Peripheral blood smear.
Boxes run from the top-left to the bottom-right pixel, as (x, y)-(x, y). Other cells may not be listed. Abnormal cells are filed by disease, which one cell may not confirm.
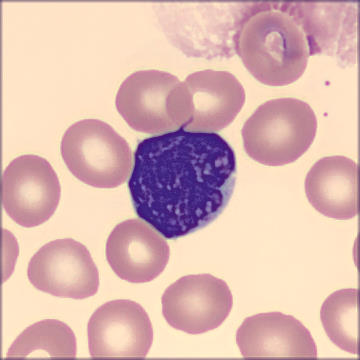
Undifferentiated blast: (126, 129)-(238, 240)